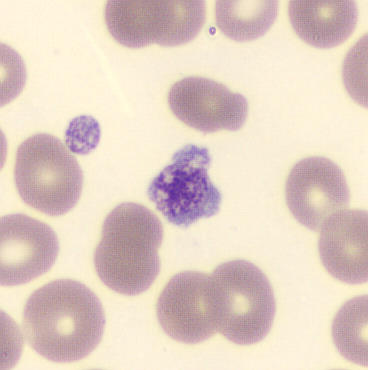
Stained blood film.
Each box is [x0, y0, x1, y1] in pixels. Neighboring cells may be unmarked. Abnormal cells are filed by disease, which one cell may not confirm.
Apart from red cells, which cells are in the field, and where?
Giant platelet: [148, 140, 222, 228]